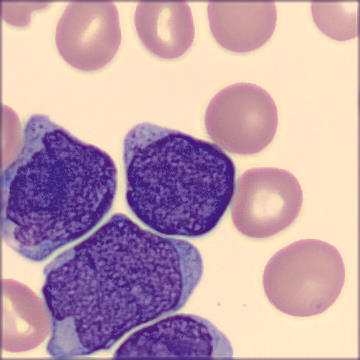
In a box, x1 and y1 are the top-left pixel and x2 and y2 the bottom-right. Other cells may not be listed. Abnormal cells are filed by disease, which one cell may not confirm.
Stained blood film.
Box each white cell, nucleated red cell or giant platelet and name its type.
Undifferentiated blast: x1=2 y1=114 x2=117 y2=263
Undifferentiated blast: x1=35 y1=211 x2=196 y2=339
Undifferentiated blast: x1=125 y1=120 x2=238 y2=241
3 cells are marked: undifferentiated blast (3).